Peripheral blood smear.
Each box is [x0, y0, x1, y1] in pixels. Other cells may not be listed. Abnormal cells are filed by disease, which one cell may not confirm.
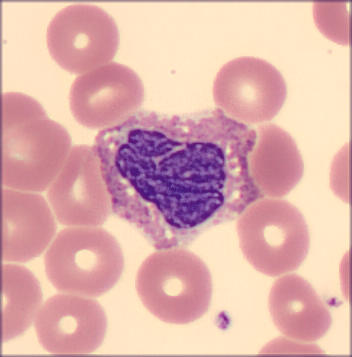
Eosinophil: [96, 105, 261, 250]